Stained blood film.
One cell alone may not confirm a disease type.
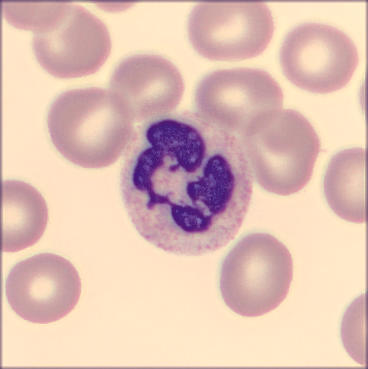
The cell is a neutrophil.